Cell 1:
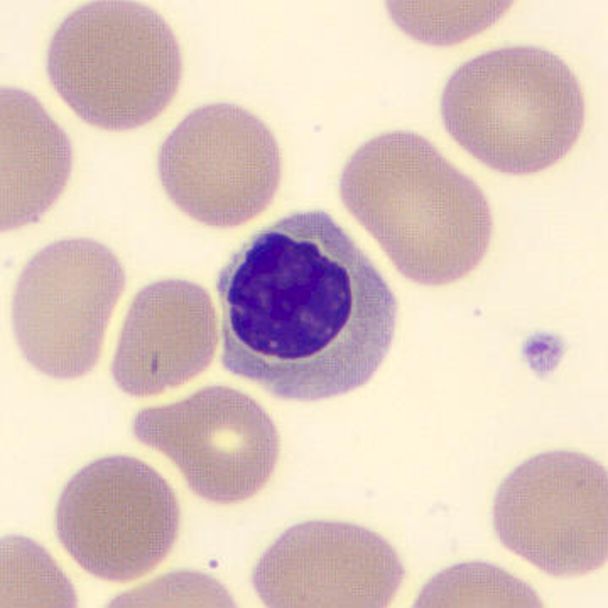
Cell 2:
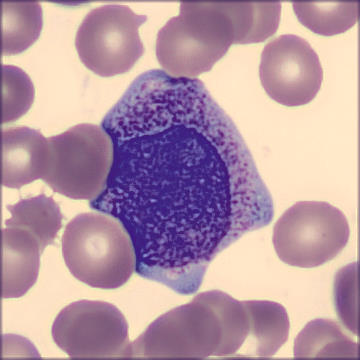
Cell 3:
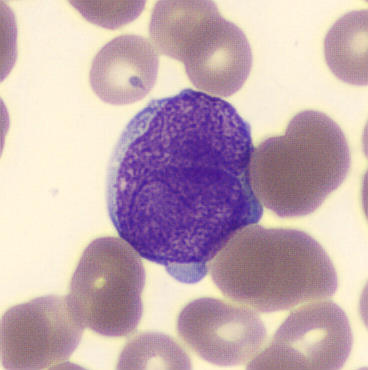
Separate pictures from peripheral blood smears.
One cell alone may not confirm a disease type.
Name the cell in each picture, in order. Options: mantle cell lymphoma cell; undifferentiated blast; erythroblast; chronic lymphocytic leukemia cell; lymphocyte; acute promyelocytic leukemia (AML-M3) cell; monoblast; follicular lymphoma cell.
Cell 1: erythroblast
Cell 2: acute promyelocytic leukemia (AML-M3) cell
Cell 3: monoblast